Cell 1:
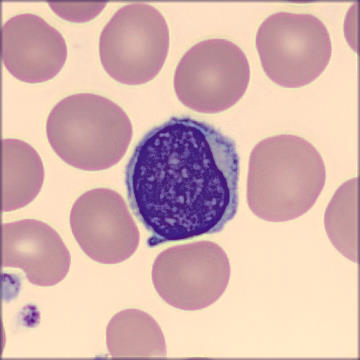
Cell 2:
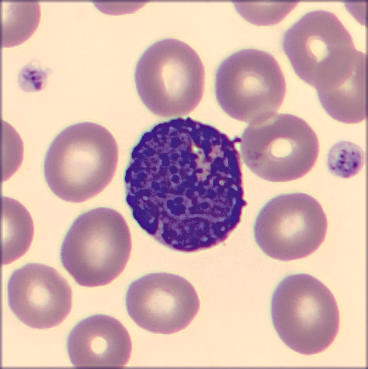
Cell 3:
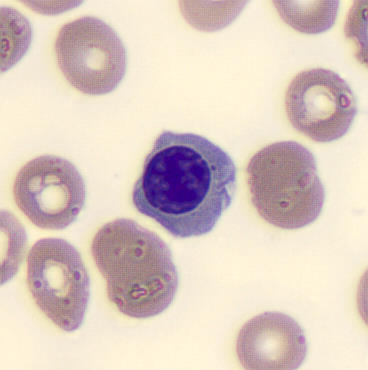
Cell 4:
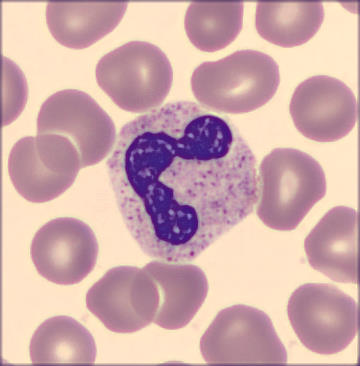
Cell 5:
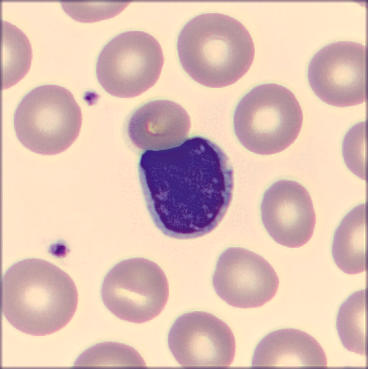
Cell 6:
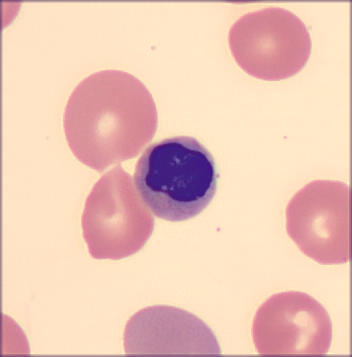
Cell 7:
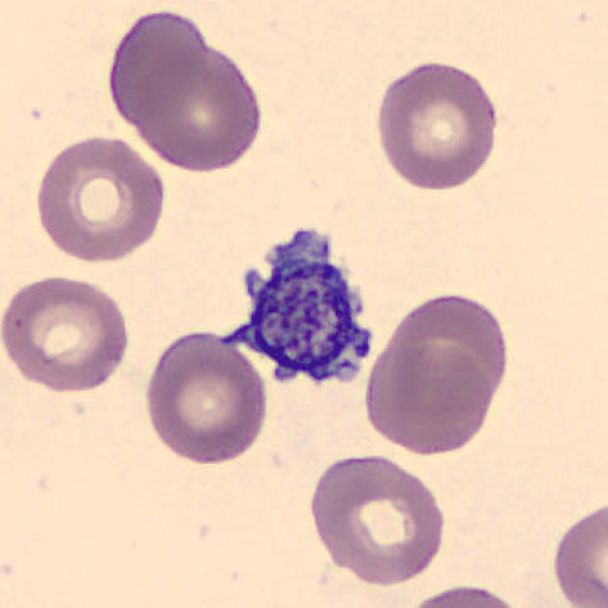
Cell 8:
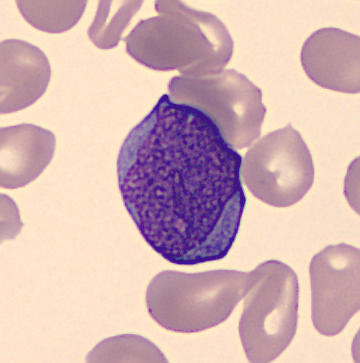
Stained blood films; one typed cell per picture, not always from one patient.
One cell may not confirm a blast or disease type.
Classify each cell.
Cell 1: chronic lymphocytic leukemia cell
Cell 2: basophil
Cell 3: erythroblast
Cell 4: neutrophil
Cell 5: chronic lymphocytic leukemia cell
Cell 6: erythroblast
Cell 7: giant platelet
Cell 8: myeloblast